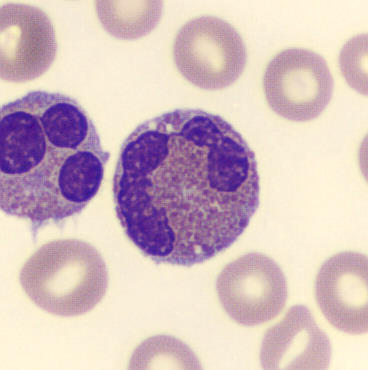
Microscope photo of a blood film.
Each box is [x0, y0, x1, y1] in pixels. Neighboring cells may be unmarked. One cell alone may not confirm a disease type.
Eosinophil: [0, 86, 109, 225]
Eosinophil: [110, 106, 263, 268]